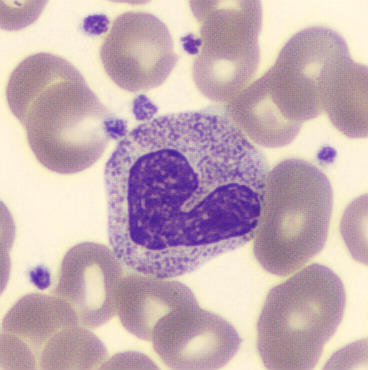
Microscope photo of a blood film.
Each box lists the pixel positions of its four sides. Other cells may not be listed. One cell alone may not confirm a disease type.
left=101, top=108, right=267, bottom=279: metamyelocyte